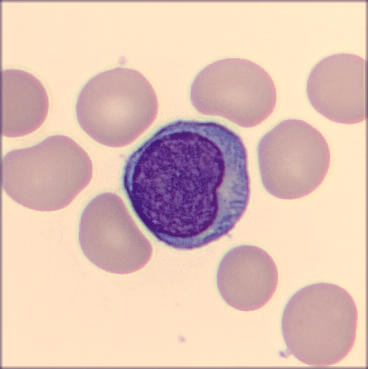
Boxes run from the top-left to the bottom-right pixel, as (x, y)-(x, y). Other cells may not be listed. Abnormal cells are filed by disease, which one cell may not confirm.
Microscope photo of a blood film.
(122, 117)-(252, 251): hyperbasophilic/activated lymphocyte